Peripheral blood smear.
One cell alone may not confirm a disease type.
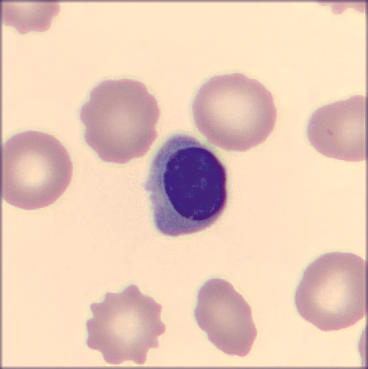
Classified as an erythroblast.